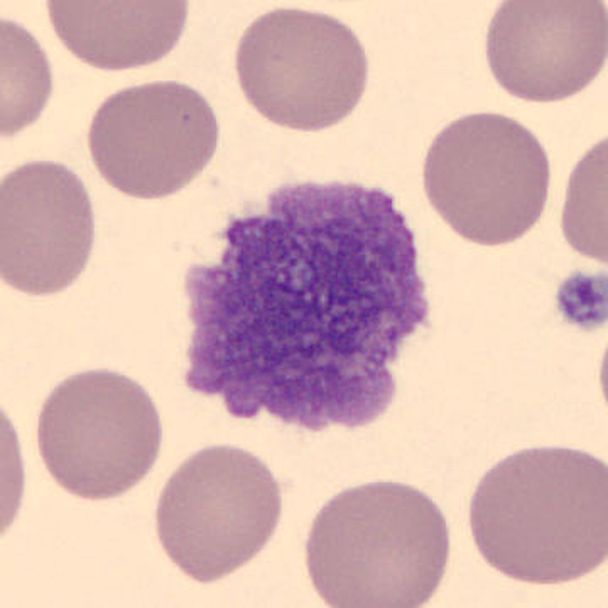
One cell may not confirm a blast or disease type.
Stained blood film.
The cell is a lysed cell.